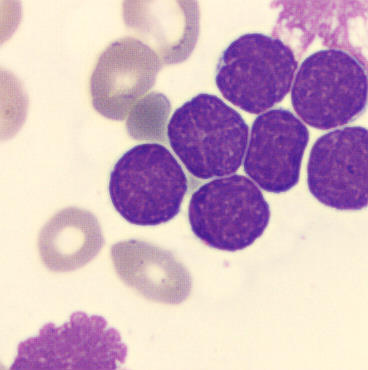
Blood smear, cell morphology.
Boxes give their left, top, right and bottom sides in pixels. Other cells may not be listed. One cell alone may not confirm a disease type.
7 cells are marked: follicular lymphoma cell (7).
left=107, top=141, right=186, bottom=226: follicular lymphoma cell
left=165, top=87, right=226, bottom=174: follicular lymphoma cell
left=191, top=156, right=266, bottom=253: follicular lymphoma cell
left=213, top=29, right=292, bottom=113: follicular lymphoma cell
left=236, top=109, right=299, bottom=196: follicular lymphoma cell
left=294, top=27, right=357, bottom=128: follicular lymphoma cell
left=306, top=135, right=368, bottom=210: follicular lymphoma cell